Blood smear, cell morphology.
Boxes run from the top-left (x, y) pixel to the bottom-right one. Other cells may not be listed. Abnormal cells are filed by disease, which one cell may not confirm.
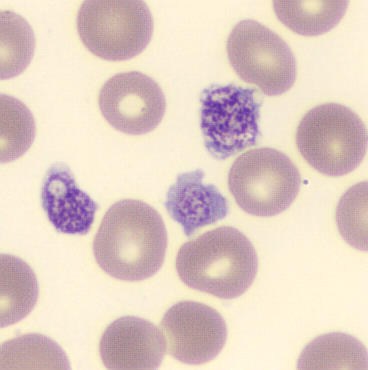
(197, 81) to (262, 159): giant platelet